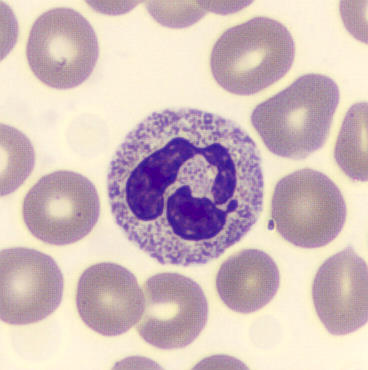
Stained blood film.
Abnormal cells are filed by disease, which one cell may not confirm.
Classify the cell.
The cell is a neutrophil.